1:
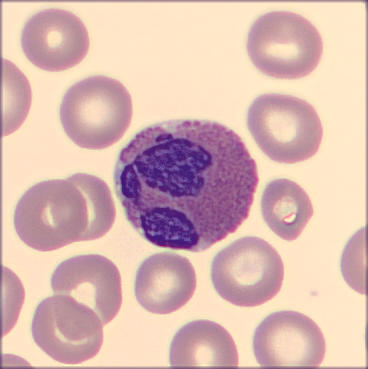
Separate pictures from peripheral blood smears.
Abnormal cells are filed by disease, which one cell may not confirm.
Eosinophil.
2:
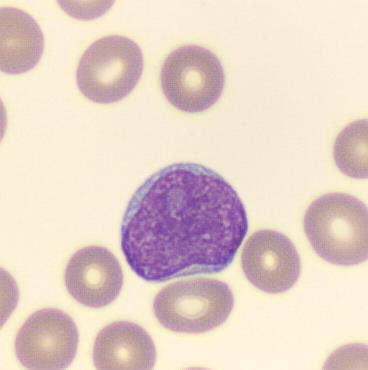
Undifferentiated blast.